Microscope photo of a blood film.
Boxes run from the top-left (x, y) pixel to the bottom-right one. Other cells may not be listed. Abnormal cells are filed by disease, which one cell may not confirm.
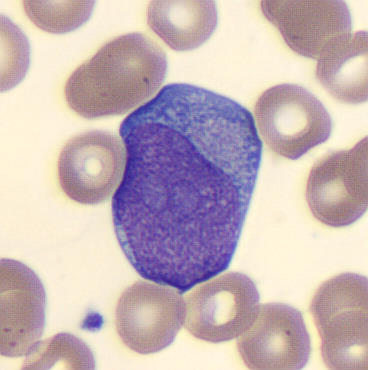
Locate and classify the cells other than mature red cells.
Myeloblast: (107, 79) to (266, 293)